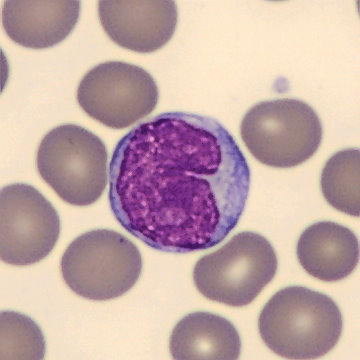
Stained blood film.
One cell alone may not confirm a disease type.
Follicular lymphoma cell.